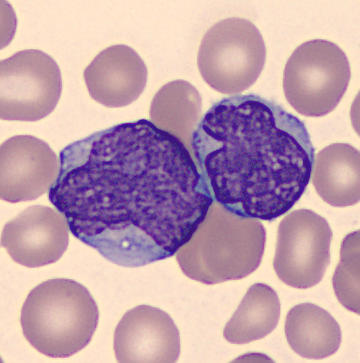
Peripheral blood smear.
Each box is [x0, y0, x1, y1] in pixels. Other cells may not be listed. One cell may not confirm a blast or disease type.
Lymphoblast: [46, 117, 211, 268]
Lymphoblast: [190, 91, 314, 221]